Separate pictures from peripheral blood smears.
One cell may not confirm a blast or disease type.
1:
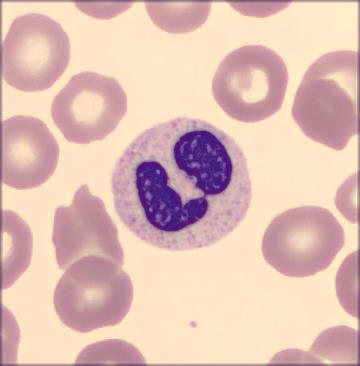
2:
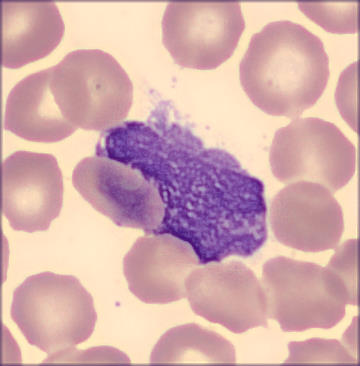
1: neutrophil
2: lysed cell